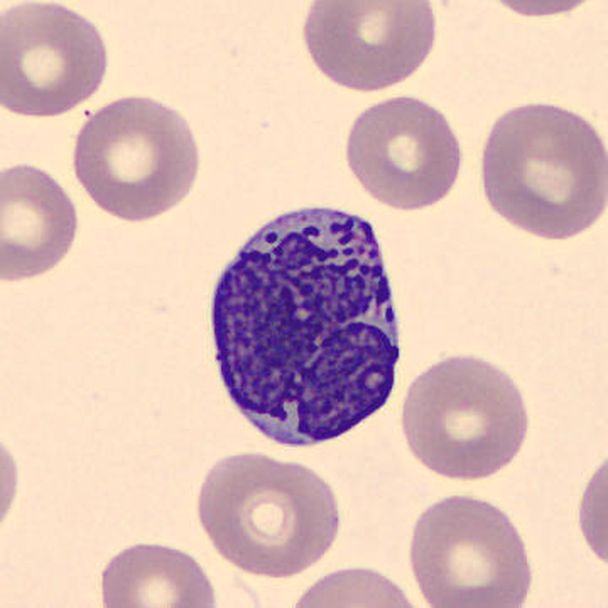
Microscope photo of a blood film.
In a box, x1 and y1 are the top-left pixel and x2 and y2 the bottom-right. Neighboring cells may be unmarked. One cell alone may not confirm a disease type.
Basophil: x1=207 y1=201 x2=404 y2=447